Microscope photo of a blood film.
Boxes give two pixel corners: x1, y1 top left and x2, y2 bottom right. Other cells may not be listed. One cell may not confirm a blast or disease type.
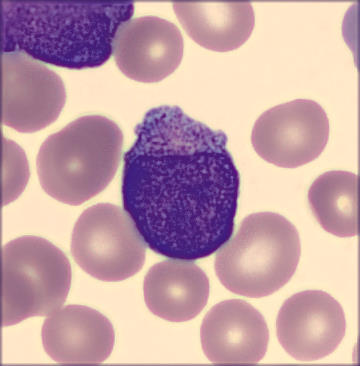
Acute promyelocytic leukemia (AML-M3) cell: x1=120 y1=106 x2=243 y2=261